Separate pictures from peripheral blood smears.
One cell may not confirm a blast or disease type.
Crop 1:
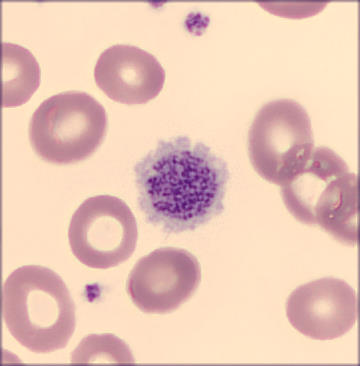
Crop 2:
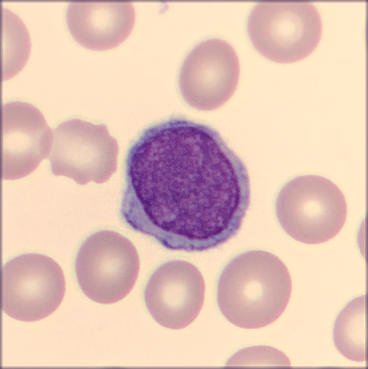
Crop 1: giant platelet
Crop 2: marginal zone lymphoma cell